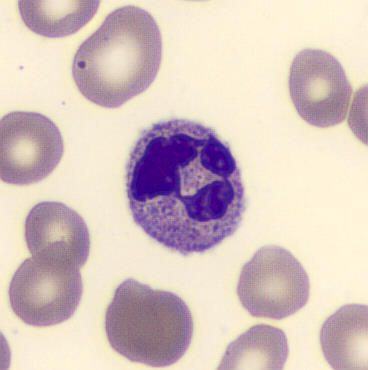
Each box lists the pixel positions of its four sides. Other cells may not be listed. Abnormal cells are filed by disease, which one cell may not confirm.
Stained blood film.
left=123, top=115, right=251, bottom=259: neutrophil